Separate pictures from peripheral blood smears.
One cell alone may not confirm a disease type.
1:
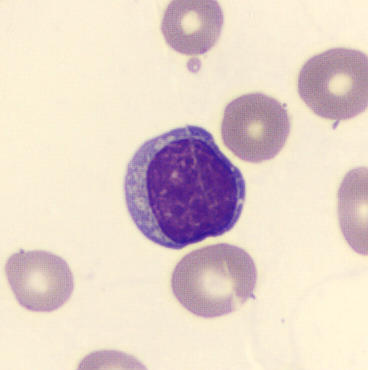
Lymphocyte.
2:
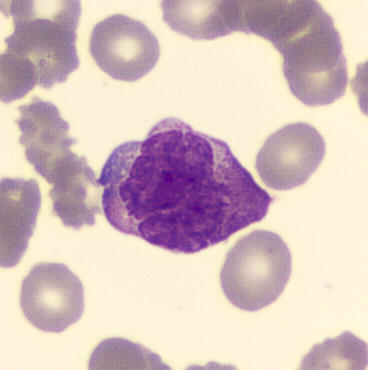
Acute promyelocytic leukemia (AML-M3) cell.
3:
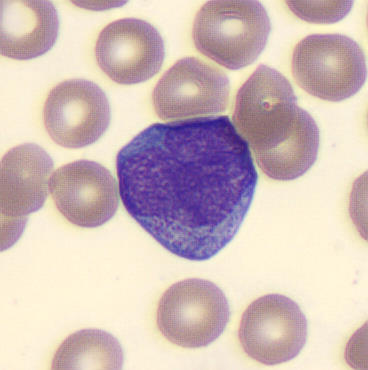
Myeloblast.
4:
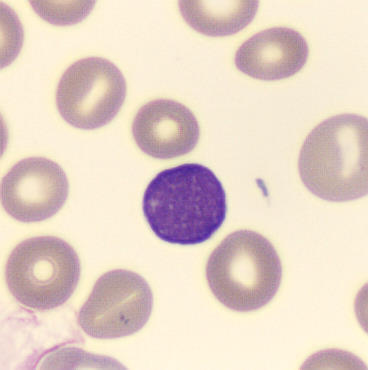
Follicular lymphoma cell.
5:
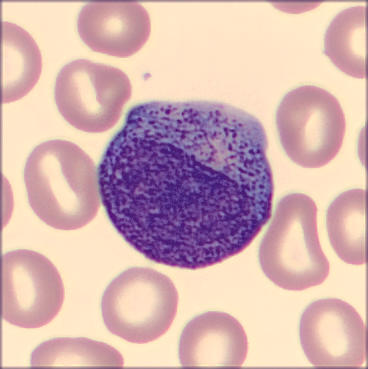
Promyelocyte.
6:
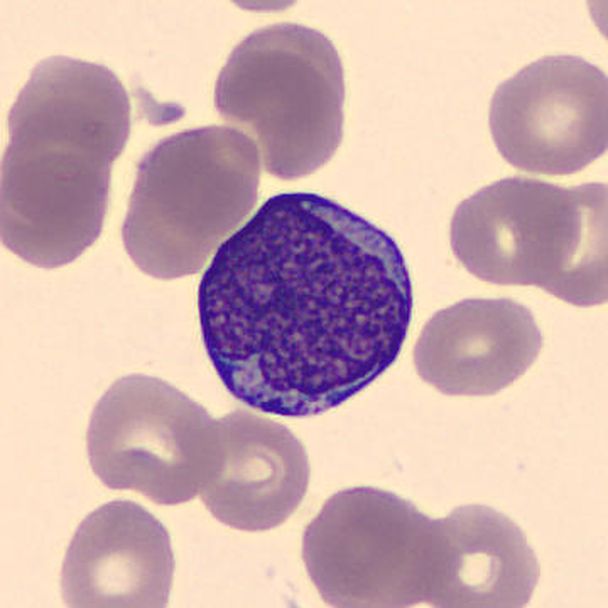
Myeloblast.